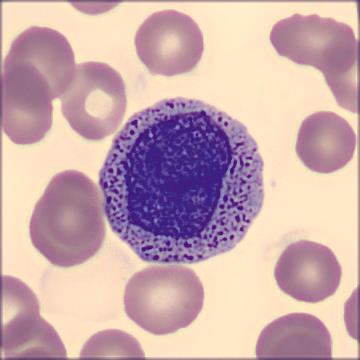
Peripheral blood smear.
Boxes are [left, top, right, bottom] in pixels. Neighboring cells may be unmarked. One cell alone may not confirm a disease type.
[95, 96, 267, 266]: acute promyelocytic leukemia (AML-M3) cell